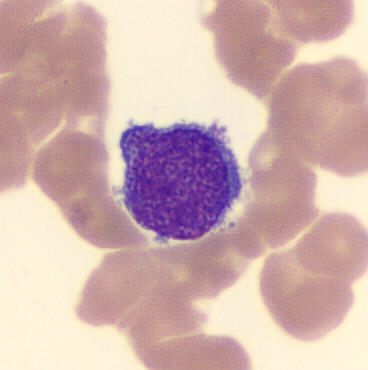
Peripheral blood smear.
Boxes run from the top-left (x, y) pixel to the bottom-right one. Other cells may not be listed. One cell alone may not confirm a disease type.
(117, 117) to (243, 241): acute promyelocytic leukemia (AML-M3) cell